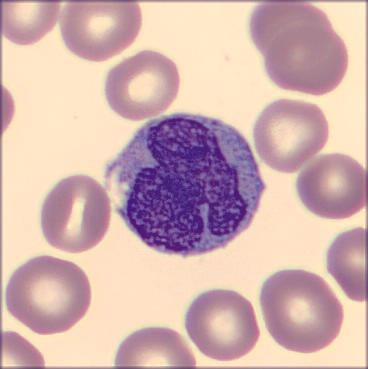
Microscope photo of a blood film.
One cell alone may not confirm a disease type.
Monocyte.